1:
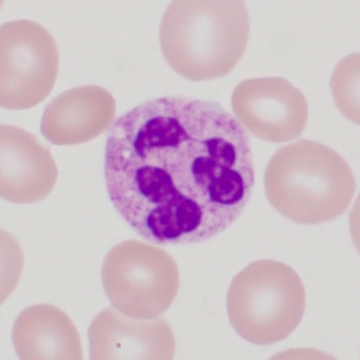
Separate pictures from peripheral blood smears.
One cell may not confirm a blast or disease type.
Neutrophil.
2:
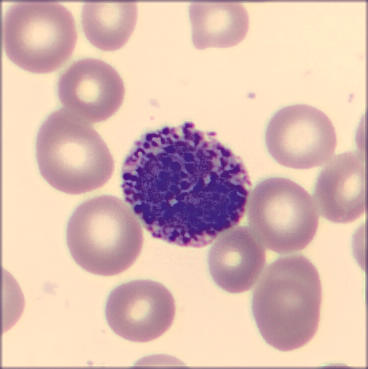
Basophil.